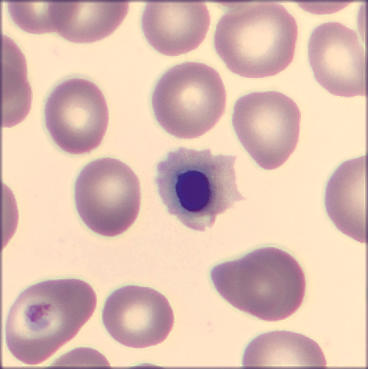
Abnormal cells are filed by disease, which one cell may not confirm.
Microscope photo of a blood film.
The cell is an erythroblast.